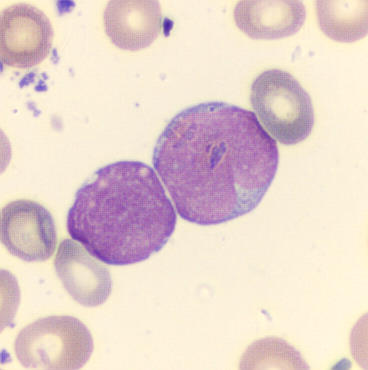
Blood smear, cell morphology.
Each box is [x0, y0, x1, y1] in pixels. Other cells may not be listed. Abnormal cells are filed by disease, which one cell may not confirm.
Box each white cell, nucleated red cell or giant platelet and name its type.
Lymphoblast: [65, 157, 177, 267]
Lymphoblast: [150, 98, 281, 226]